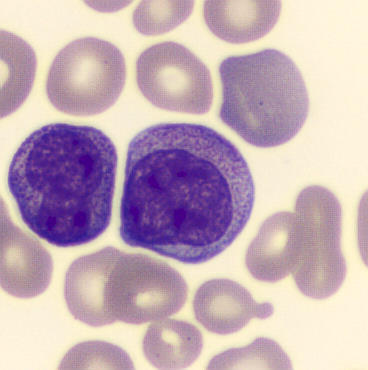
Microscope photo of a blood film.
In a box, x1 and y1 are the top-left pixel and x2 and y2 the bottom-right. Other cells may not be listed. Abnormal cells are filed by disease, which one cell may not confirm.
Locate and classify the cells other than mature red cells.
Myelocyte: x1=5 y1=120 x2=121 y2=247
Metamyelocyte: x1=118 y1=119 x2=258 y2=266